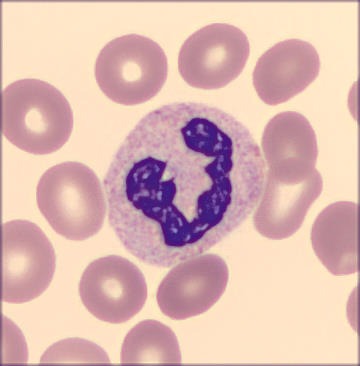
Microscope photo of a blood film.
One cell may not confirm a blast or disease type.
Classified as a neutrophil.